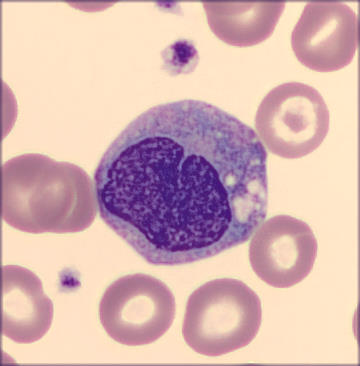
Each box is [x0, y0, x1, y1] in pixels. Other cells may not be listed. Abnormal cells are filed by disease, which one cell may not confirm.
Peripheral blood smear.
[91, 98, 269, 268]: monocyte